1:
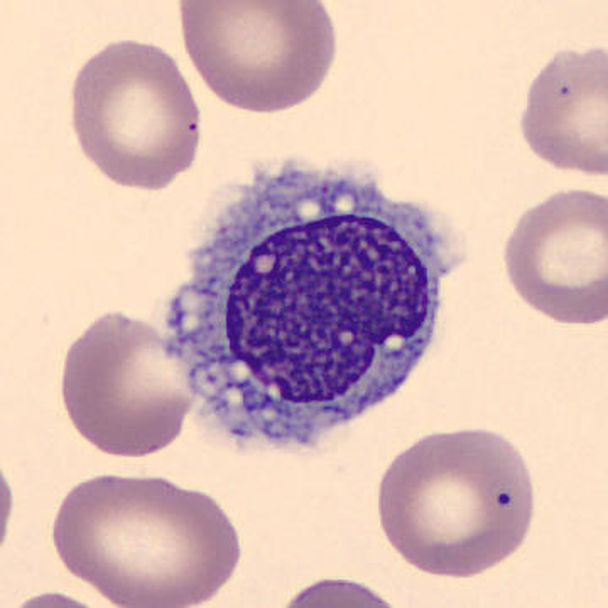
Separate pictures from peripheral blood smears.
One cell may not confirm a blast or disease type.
Monocyte.
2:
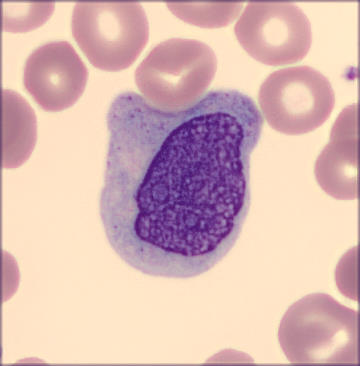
Monocyte.
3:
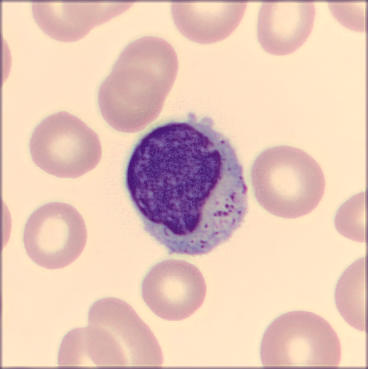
Large granular lymphocyte.